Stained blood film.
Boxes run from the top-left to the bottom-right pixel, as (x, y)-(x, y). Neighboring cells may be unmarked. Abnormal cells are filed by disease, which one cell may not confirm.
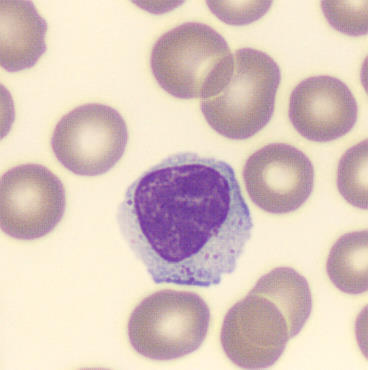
Large granular lymphocyte: (118, 148)-(254, 289)